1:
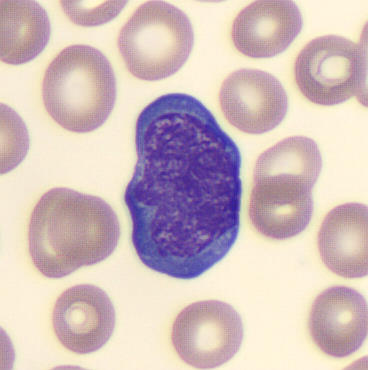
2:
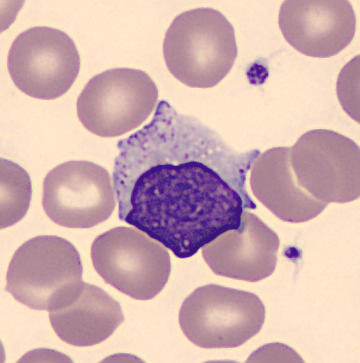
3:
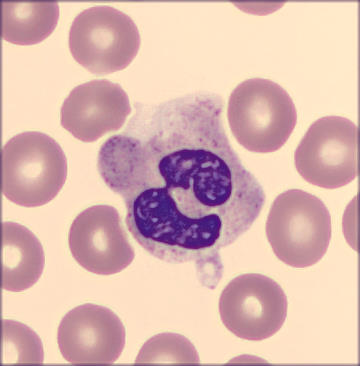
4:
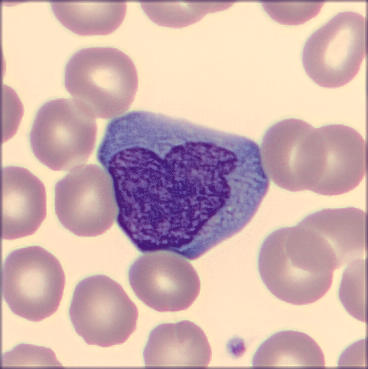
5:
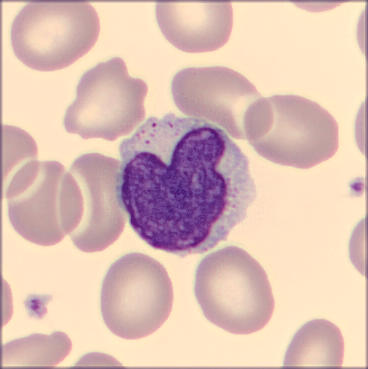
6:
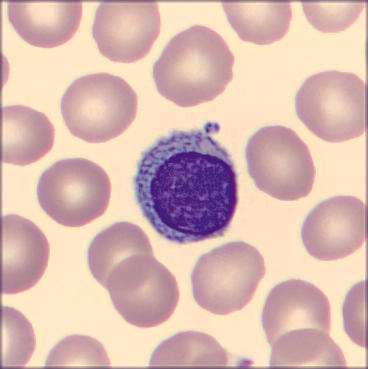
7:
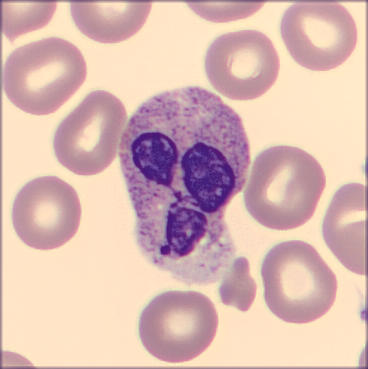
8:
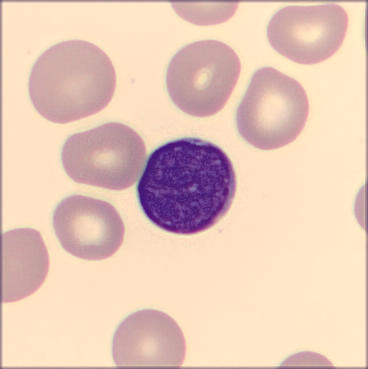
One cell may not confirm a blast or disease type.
Cells from blood smears; they may come from different patients.
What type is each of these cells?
1: hyperbasophilic/activated lymphocyte
2: large granular lymphocyte
3: neutrophil
4: hyperbasophilic/activated lymphocyte
5: large granular lymphocyte
6: lymphocyte
7: neutrophil
8: chronic lymphocytic leukemia cell